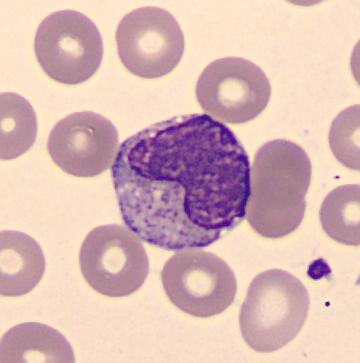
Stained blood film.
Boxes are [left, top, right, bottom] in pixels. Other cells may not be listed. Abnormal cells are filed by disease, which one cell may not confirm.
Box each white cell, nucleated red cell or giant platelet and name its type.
Metamyelocyte: [109, 113, 252, 253]